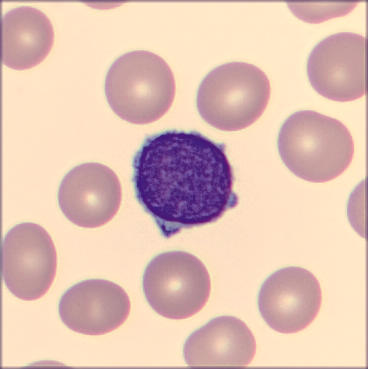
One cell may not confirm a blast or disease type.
Stained blood film.
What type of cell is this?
Lymphocyte.